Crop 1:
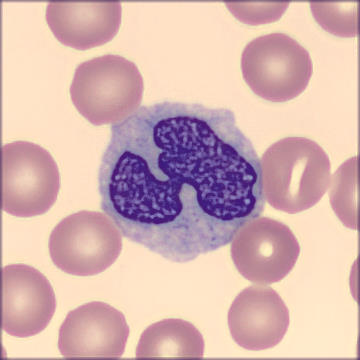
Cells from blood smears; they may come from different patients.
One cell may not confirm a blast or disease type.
Monocyte.
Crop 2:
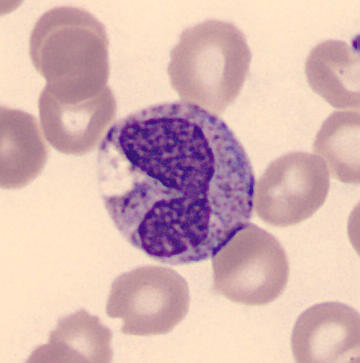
Metamyelocyte.